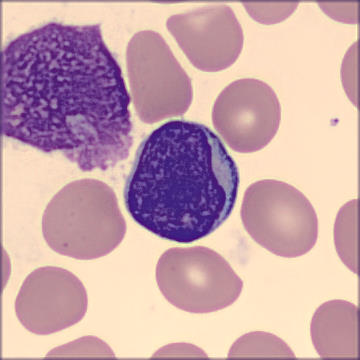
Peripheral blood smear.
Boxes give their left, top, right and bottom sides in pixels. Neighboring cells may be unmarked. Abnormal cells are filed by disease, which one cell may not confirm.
Lysed cell: left=2, top=31, right=130, bottom=157
Chronic lymphocytic leukemia cell: left=123, top=118, right=239, bottom=243